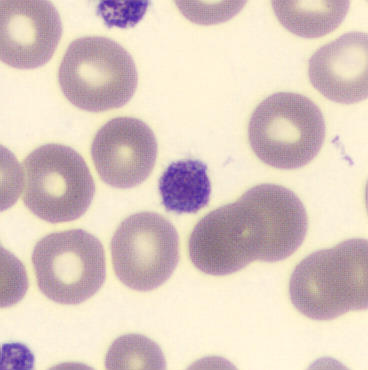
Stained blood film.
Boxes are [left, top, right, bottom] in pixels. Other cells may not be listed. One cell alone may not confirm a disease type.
[144, 135, 219, 224]: giant platelet